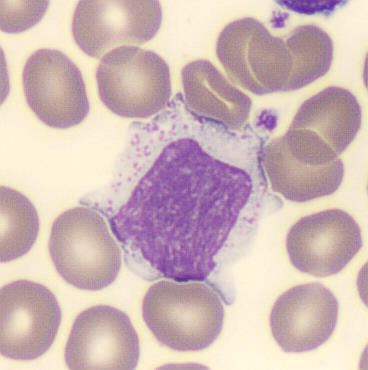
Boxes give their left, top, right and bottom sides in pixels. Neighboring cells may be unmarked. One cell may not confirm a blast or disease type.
Microscope photo of a blood film.
Large granular lymphocyte: left=105, top=97, right=265, bottom=301
Large granular lymphocyte: left=264, top=0, right=362, bottom=21